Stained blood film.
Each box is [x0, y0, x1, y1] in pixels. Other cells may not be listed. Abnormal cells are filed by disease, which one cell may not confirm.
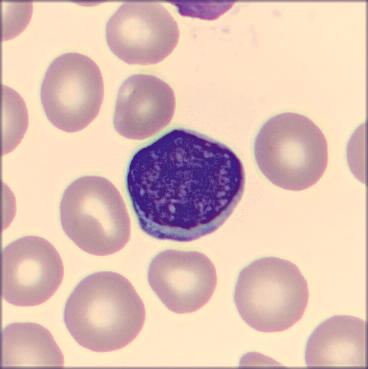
Chronic lymphocytic leukemia cell: [123, 126, 245, 241]